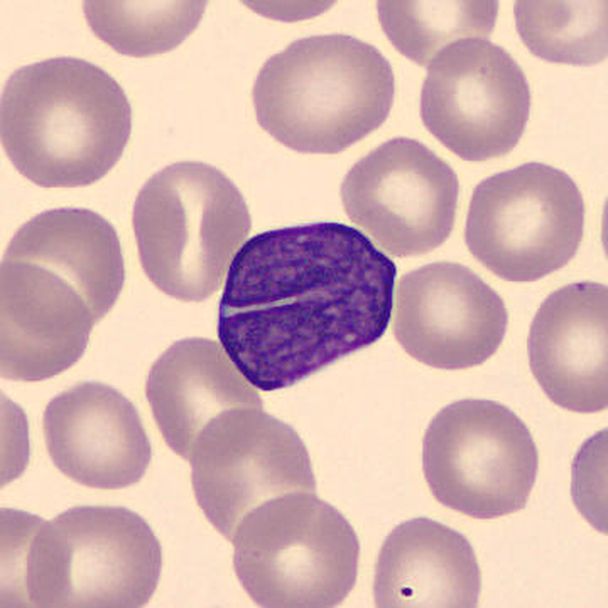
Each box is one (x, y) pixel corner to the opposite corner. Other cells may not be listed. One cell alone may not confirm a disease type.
Blood smear, cell morphology.
(215, 218) to (398, 392): follicular lymphoma cell